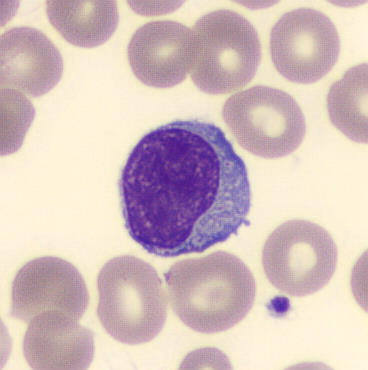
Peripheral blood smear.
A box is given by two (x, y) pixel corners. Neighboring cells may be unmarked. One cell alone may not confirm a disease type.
(115, 117)-(254, 260): hyperbasophilic/activated lymphocyte